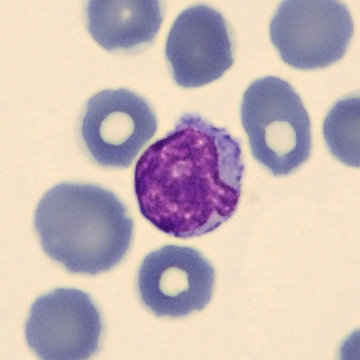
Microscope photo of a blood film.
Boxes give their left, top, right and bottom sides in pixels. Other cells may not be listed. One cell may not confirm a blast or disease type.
Chronic lymphocytic leukemia cell: left=131, top=112, right=248, bottom=240